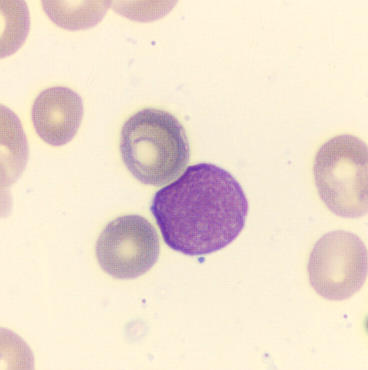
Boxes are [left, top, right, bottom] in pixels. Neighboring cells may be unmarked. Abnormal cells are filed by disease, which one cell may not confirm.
Microscope photo of a blood film.
Lymphoblast: [149, 160, 250, 259]